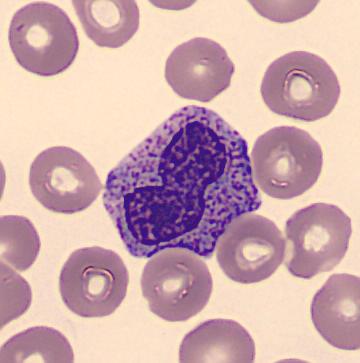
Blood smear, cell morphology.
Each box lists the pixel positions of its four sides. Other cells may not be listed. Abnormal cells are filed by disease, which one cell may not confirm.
Metamyelocyte: left=101, top=104, right=261, bottom=262